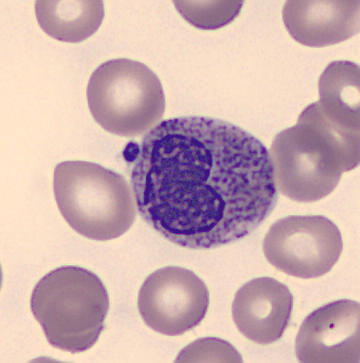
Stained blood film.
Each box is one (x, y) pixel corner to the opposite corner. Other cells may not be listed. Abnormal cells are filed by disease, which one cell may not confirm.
(126, 113) to (277, 252): metamyelocyte